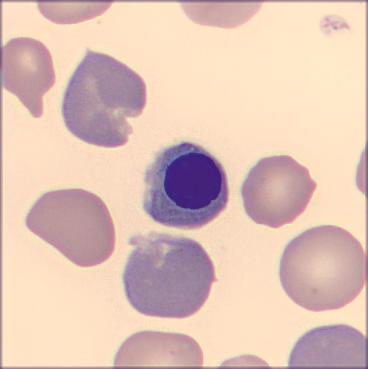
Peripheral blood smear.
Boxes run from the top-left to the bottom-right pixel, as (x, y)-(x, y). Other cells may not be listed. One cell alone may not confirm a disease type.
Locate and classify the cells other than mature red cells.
Erythroblast: (140, 138)-(230, 230)